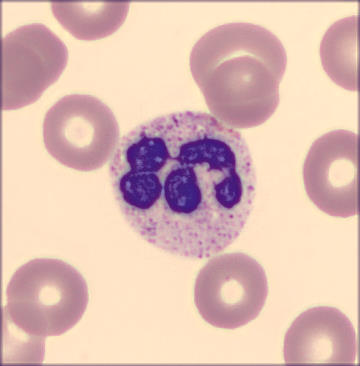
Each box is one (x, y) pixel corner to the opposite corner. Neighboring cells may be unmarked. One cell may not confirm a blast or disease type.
Microscope photo of a blood film.
(109, 108) to (257, 261): neutrophil